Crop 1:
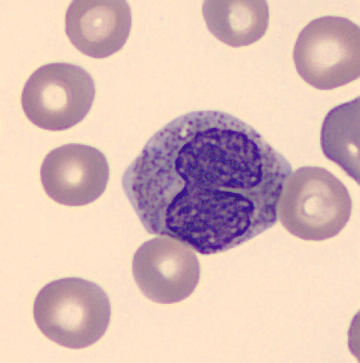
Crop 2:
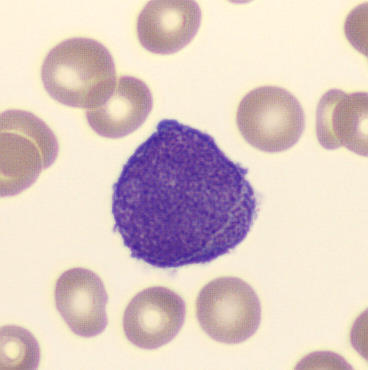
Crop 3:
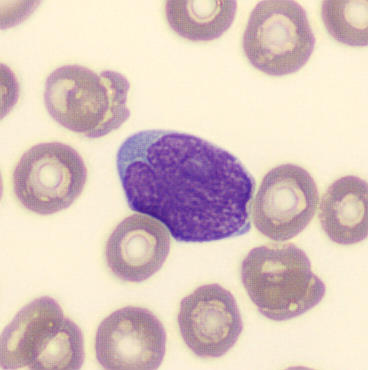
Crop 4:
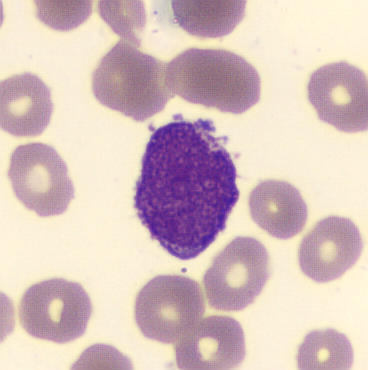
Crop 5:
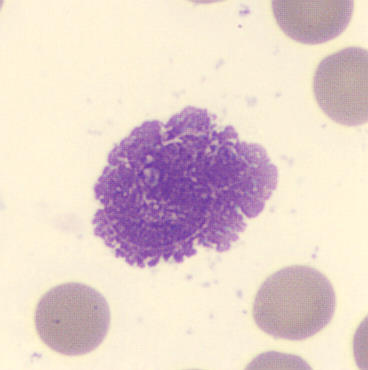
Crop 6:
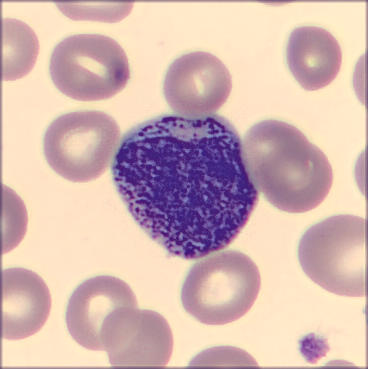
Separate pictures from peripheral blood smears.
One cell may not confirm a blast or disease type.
Crop 1: metamyelocyte
Crop 2: acute promyelocytic leukemia (AML-M3) cell
Crop 3: undifferentiated blast
Crop 4: acute promyelocytic leukemia (AML-M3) cell
Crop 5: lysed cell
Crop 6: myelocyte